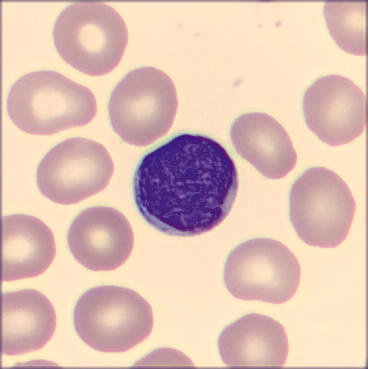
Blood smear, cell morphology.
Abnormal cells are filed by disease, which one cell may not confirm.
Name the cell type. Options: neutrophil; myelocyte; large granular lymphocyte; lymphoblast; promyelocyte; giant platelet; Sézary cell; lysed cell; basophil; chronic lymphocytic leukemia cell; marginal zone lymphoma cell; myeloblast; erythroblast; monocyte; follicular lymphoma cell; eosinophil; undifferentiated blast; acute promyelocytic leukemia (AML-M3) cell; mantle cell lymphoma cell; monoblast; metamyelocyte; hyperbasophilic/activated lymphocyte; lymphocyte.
The cell is a chronic lymphocytic leukemia cell.